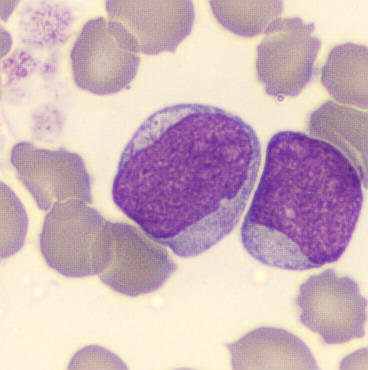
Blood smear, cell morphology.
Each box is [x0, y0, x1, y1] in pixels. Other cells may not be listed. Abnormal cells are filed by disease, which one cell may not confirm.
[97, 97, 251, 255]: monoblast
[239, 127, 365, 274]: myeloblast